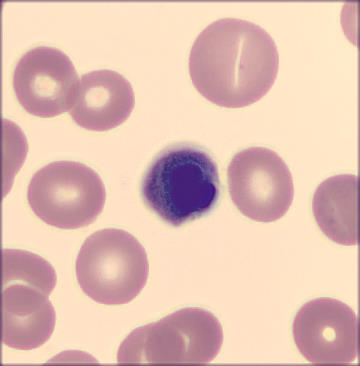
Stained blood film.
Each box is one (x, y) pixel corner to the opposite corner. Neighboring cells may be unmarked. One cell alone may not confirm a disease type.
Erythroblast: (138, 144) to (221, 226)